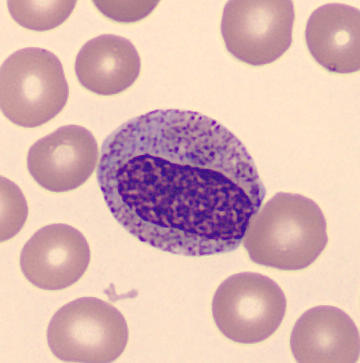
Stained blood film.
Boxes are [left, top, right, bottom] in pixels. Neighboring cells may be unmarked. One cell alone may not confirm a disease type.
Metamyelocyte: [95, 103, 266, 257]